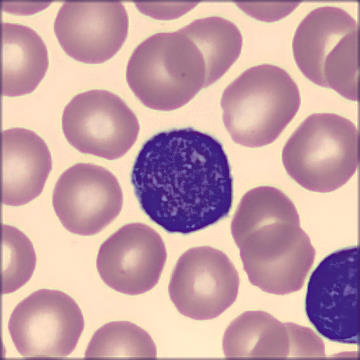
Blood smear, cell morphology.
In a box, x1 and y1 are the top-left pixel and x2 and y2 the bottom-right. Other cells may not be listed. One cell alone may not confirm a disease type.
Chronic lymphocytic leukemia cell: x1=130 y1=124 x2=234 y2=234